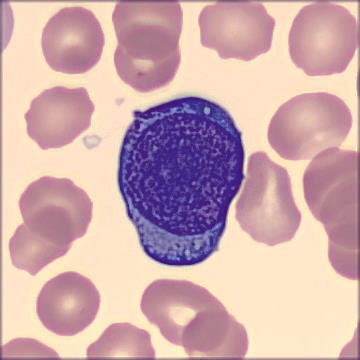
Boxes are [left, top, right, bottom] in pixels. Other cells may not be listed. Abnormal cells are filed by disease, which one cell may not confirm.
Microscope photo of a blood film.
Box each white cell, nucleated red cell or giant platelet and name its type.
Lymphoblast: [113, 94, 249, 268]